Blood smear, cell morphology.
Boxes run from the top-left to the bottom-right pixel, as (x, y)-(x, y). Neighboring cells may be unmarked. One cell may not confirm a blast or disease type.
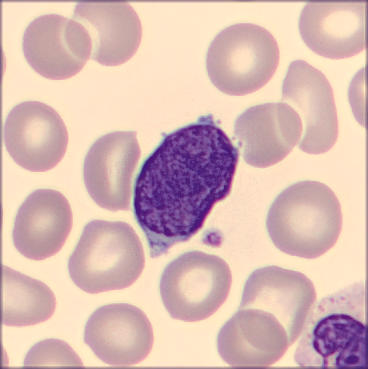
Sézary cell: (130, 114)-(239, 257)